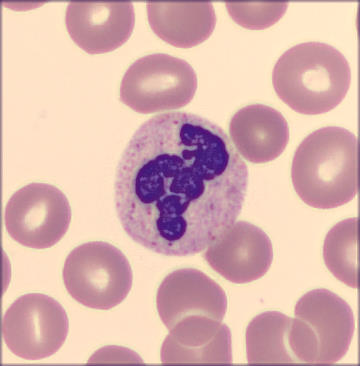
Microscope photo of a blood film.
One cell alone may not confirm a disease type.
The cell is a neutrophil.